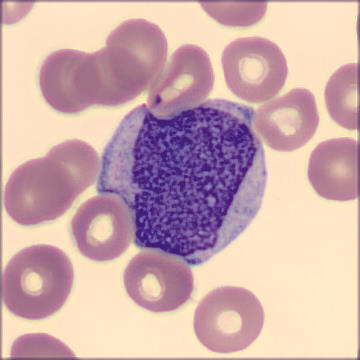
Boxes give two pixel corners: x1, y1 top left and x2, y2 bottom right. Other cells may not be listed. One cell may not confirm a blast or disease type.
Blood smear, cell morphology.
x1=96 y1=97 x2=270 y2=267: acute promyelocytic leukemia (AML-M3) cell